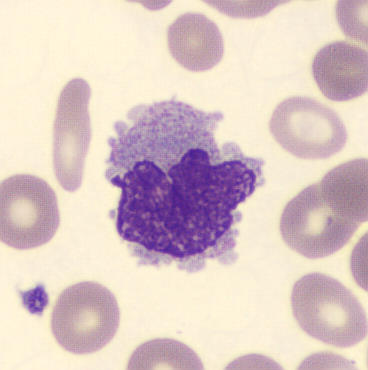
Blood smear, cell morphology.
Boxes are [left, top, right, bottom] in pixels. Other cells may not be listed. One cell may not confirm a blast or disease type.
Monocyte: [101, 99, 264, 275]